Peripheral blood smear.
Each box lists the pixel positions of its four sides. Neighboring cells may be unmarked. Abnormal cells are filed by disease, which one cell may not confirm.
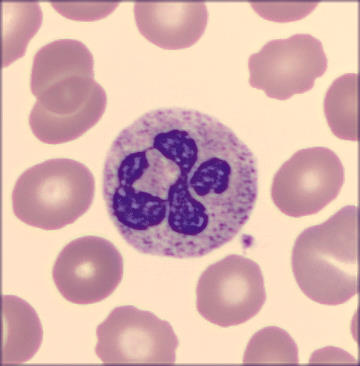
Neutrophil: left=101, top=104, right=257, bottom=259